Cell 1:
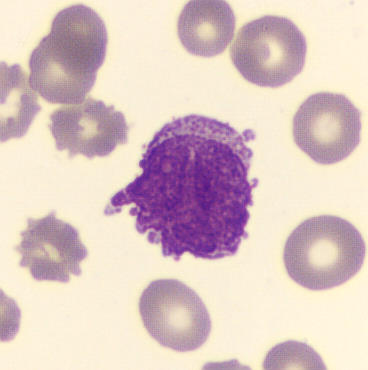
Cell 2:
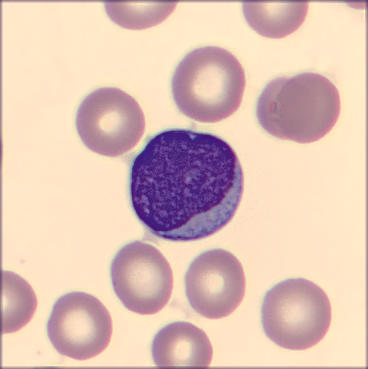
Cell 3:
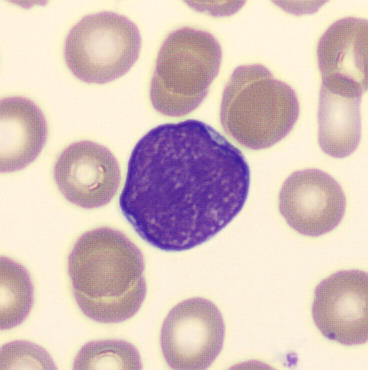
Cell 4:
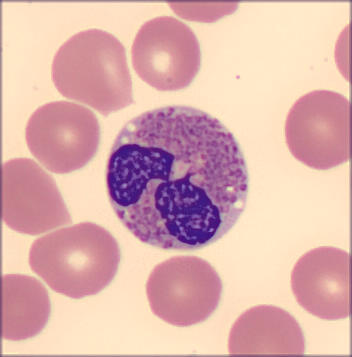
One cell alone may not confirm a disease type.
Separate pictures from peripheral blood smears.
Cell 1: acute promyelocytic leukemia (AML-M3) cell
Cell 2: lymphocyte
Cell 3: mantle cell lymphoma cell
Cell 4: eosinophil